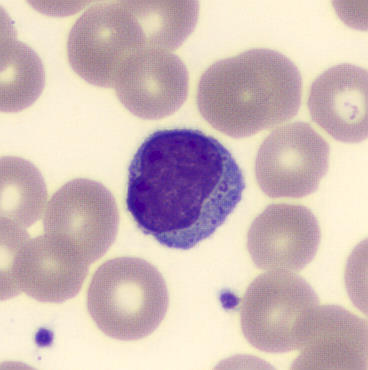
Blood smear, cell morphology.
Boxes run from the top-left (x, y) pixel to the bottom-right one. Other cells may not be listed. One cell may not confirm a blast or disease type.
Large granular lymphocyte: (123, 124) to (247, 250)